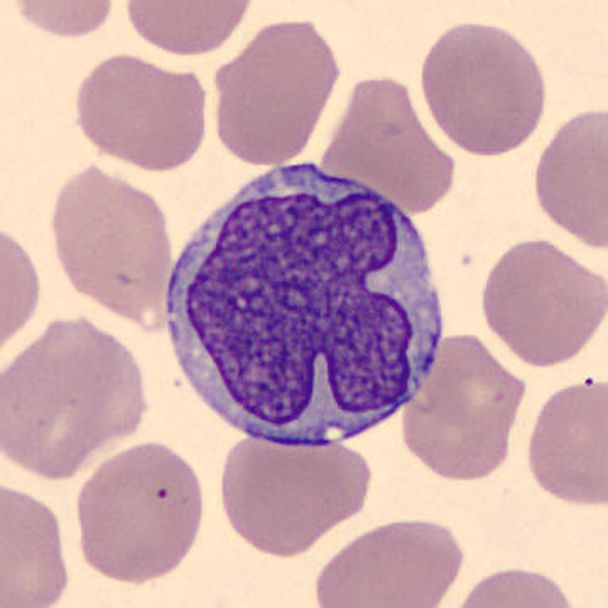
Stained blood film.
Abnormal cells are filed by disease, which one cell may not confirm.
This is a monoblast.